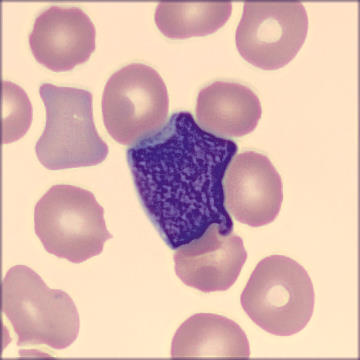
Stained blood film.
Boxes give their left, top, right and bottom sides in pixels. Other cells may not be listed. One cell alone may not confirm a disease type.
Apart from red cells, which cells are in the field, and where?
Lymphoblast: left=125, top=111, right=239, bottom=256